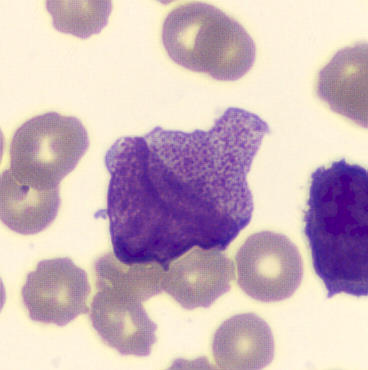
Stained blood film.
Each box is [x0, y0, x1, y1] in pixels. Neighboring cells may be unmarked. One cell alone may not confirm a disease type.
[99, 114, 265, 292]: acute promyelocytic leukemia (AML-M3) cell